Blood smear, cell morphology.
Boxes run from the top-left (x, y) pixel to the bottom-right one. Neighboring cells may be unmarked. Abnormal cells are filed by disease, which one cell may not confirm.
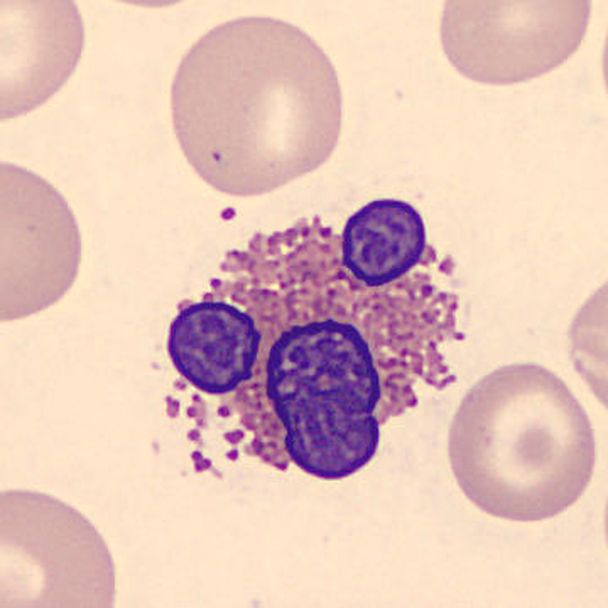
Eosinophil: (168, 199) to (457, 486)